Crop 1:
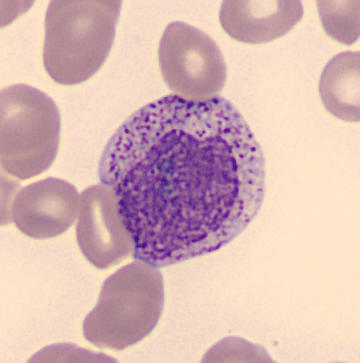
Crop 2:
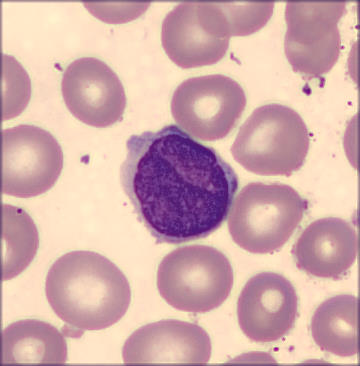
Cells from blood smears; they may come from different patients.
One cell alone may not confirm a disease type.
Crop 1: myelocyte
Crop 2: Sézary cell